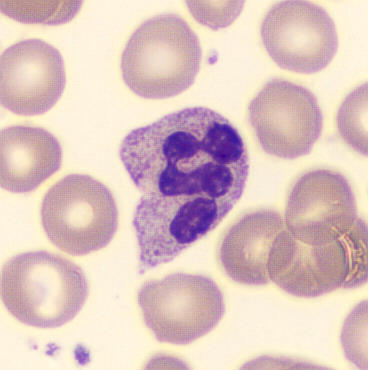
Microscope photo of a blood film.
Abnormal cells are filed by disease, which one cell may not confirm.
Neutrophil.